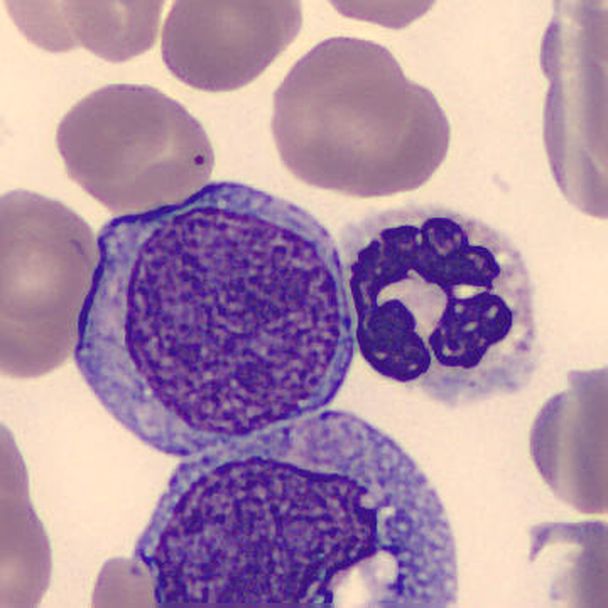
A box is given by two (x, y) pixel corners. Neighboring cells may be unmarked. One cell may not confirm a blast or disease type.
Peripheral blood smear.
Monoblast: (75, 178)-(353, 455)
Neutrophil: (353, 184)-(553, 376)